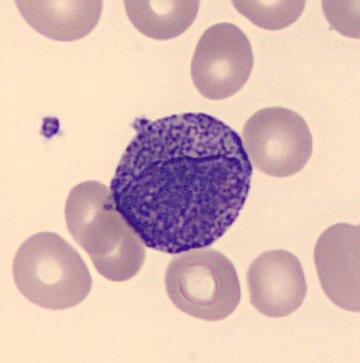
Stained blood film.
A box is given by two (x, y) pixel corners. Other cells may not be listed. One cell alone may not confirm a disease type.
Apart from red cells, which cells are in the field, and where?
Promyelocyte: (109, 109)-(254, 256)